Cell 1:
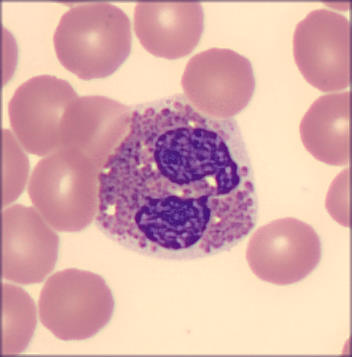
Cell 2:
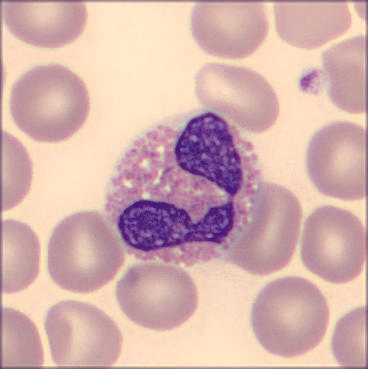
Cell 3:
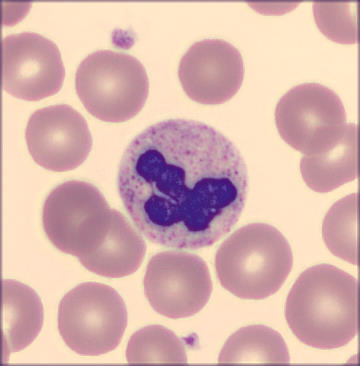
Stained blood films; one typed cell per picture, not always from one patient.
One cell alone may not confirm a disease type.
Cell 1: eosinophil
Cell 2: eosinophil
Cell 3: neutrophil